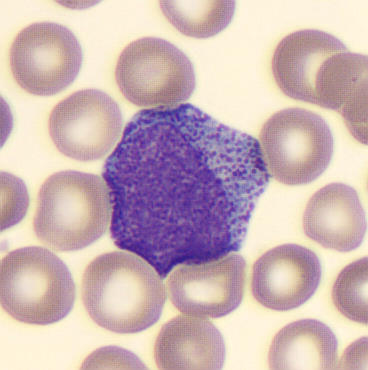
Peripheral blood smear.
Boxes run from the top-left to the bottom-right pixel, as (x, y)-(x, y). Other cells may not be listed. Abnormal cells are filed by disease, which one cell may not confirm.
(98, 98)-(273, 279): promyelocyte